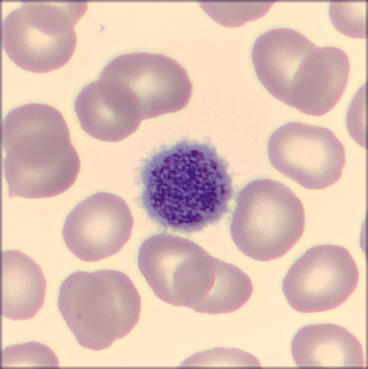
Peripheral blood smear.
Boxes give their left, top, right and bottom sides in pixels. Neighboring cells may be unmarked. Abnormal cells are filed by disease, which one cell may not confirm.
Giant platelet: left=136, top=137, right=235, bottom=232